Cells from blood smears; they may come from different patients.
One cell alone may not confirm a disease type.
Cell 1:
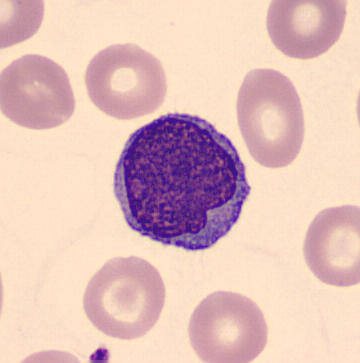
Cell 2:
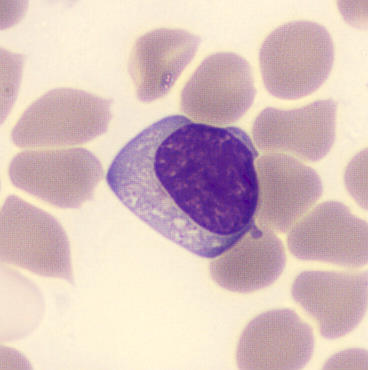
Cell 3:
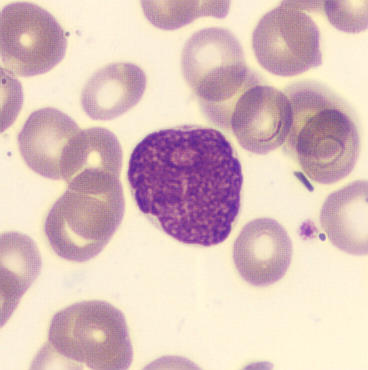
Cell 1: marginal zone lymphoma cell
Cell 2: hyperbasophilic/activated lymphocyte
Cell 3: lymphoblast